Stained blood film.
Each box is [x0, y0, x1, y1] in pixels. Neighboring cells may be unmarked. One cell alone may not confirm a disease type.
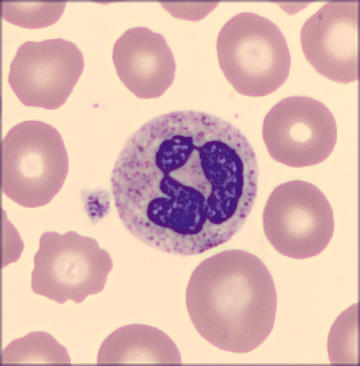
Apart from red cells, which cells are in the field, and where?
Neutrophil: [108, 107, 260, 258]